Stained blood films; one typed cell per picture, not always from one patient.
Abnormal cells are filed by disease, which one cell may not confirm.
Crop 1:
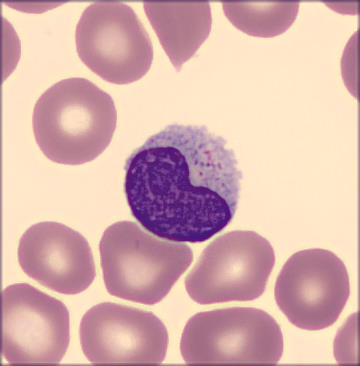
Large granular lymphocyte.
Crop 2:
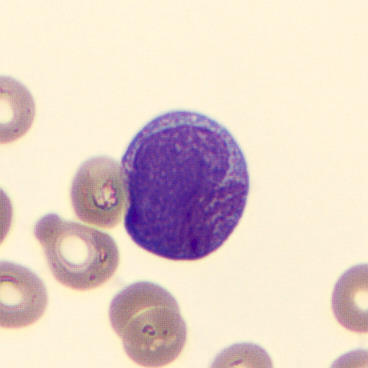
Acute promyelocytic leukemia (AML-M3) cell.